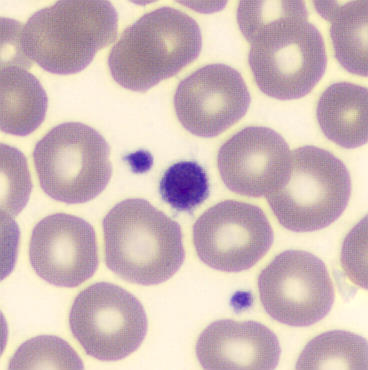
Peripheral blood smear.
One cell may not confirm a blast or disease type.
Cell type: giant platelet.